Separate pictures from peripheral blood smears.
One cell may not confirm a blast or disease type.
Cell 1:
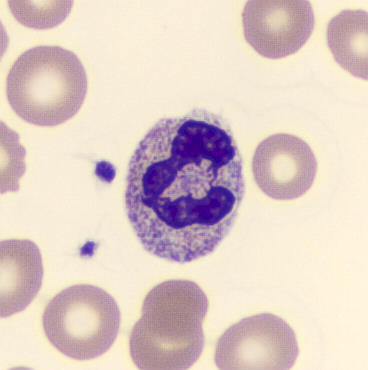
Neutrophil.
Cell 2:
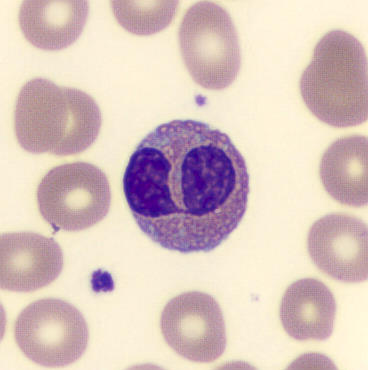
Eosinophil.
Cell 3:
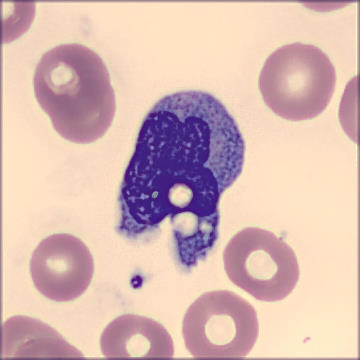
Monocyte.
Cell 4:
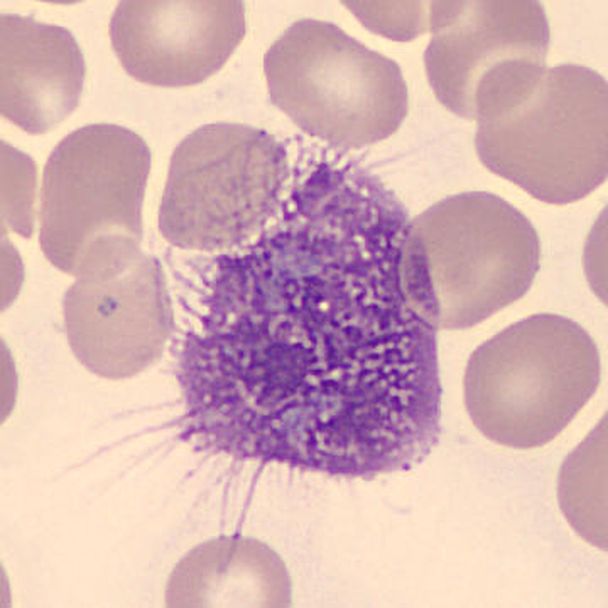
Lysed cell.